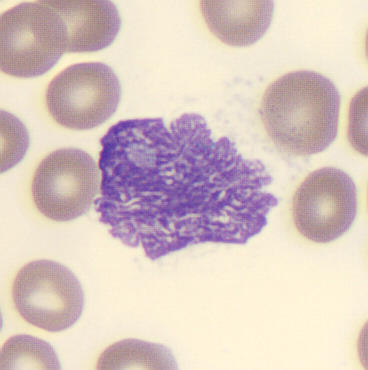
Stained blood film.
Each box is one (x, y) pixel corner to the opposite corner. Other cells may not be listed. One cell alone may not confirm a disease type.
Lysed cell: (89, 107) to (280, 269)